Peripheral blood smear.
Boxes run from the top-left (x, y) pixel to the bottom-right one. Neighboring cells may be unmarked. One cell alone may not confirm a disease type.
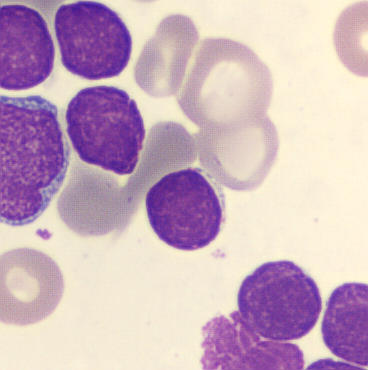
5 cells are marked: follicular lymphoma cell (5).
Follicular lymphoma cell: (1, 2) to (64, 91)
Follicular lymphoma cell: (37, 4) to (139, 77)
Follicular lymphoma cell: (49, 81) to (151, 166)
Follicular lymphoma cell: (143, 168) to (225, 251)
Follicular lymphoma cell: (234, 257) to (322, 342)